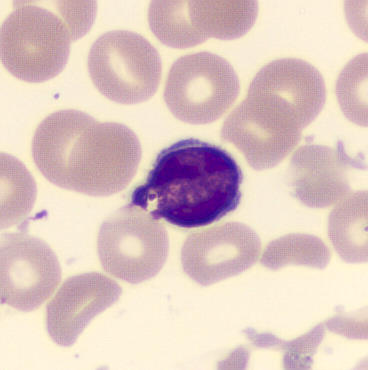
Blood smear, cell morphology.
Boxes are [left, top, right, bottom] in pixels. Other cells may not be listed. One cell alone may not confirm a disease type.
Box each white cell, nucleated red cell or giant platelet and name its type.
Follicular lymphoma cell: [137, 133, 245, 229]